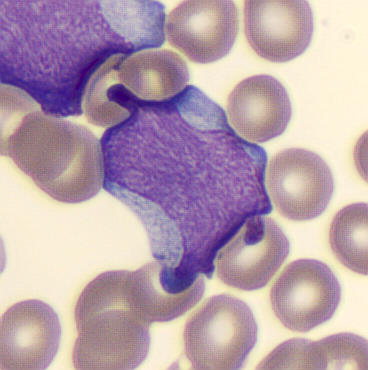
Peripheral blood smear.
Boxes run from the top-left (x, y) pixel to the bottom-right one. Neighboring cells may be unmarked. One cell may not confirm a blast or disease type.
(0, 0) to (102, 131): myeloblast
(96, 84) to (274, 290): myeloblast